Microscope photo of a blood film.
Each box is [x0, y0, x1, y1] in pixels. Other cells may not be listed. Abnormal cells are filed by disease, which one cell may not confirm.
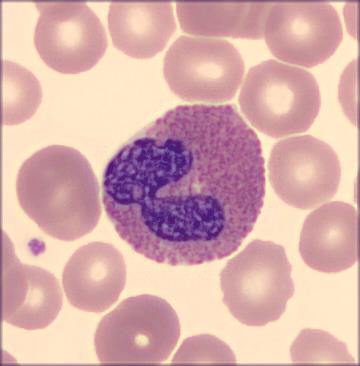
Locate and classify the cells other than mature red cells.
Eosinophil: [99, 103, 267, 267]